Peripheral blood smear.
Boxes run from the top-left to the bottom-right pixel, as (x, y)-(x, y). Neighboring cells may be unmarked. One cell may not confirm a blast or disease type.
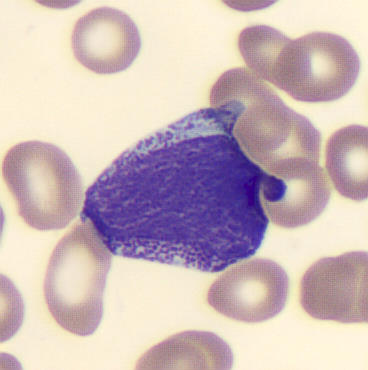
Myeloblast: (79, 104)-(276, 276)